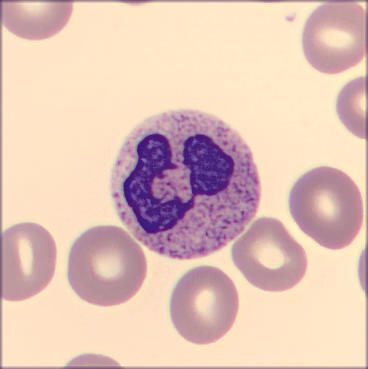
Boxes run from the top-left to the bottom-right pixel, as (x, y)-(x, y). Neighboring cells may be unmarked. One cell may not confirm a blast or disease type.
Blood smear, cell morphology.
Neutrophil: (108, 106)-(261, 259)